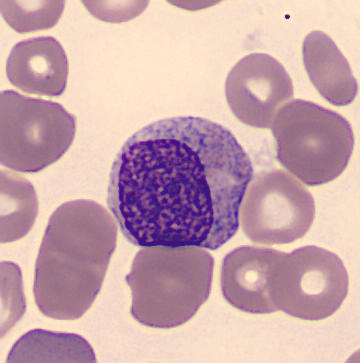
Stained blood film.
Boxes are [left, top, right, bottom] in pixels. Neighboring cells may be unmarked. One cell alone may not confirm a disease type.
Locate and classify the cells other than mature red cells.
Myelocyte: [104, 114, 253, 253]